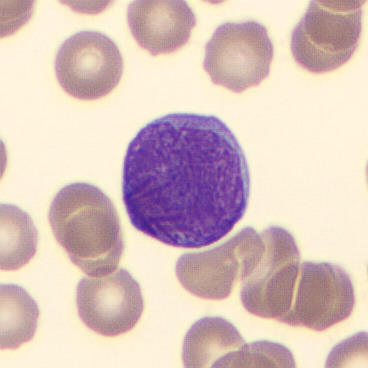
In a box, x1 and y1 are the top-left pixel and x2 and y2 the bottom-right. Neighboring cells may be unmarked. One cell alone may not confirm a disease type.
Peripheral blood smear.
x1=118 y1=106 x2=255 y2=252: acute promyelocytic leukemia (AML-M3) cell